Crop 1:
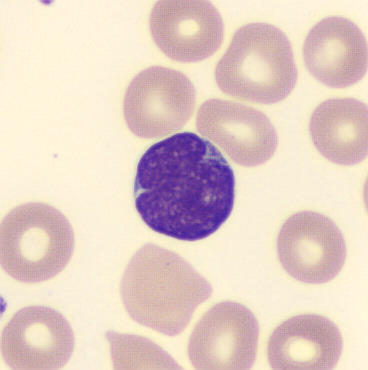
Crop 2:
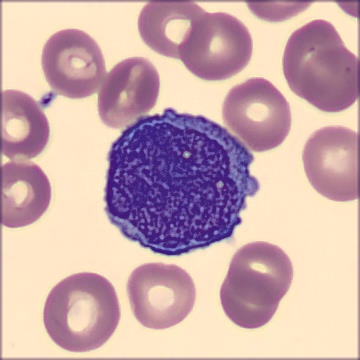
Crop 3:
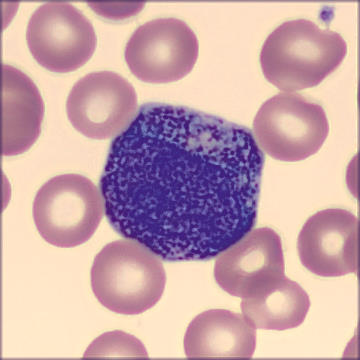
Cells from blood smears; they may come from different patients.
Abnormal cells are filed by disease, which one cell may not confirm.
Crop 1: mantle cell lymphoma cell
Crop 2: acute promyelocytic leukemia (AML-M3) cell
Crop 3: promyelocyte